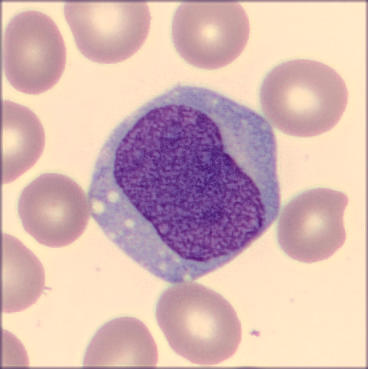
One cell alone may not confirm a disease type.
Microscope photo of a blood film.
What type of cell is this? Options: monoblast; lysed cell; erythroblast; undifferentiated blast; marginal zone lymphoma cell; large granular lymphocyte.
The cell is a monoblast.